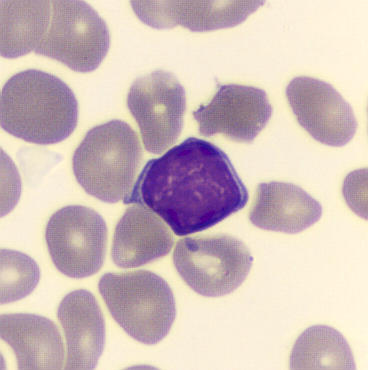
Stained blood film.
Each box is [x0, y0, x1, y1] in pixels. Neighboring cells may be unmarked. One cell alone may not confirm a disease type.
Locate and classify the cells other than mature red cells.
Chronic lymphocytic leukemia cell: [129, 136, 249, 236]